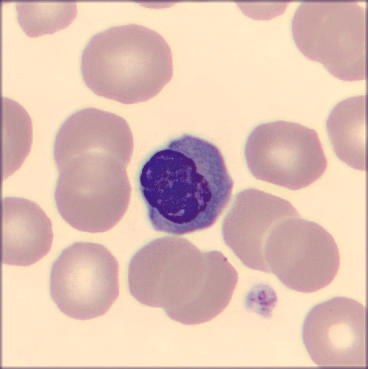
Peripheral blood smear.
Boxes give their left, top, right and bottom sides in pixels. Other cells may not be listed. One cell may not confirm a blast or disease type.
Erythroblast: left=137, top=133, right=232, bottom=235